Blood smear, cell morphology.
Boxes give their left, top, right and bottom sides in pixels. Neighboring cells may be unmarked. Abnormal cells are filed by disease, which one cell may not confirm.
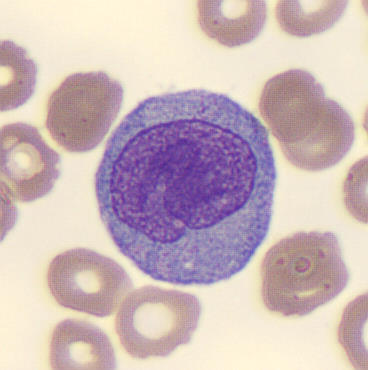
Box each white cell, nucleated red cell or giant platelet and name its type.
Monoblast: left=91, top=83, right=280, bottom=290